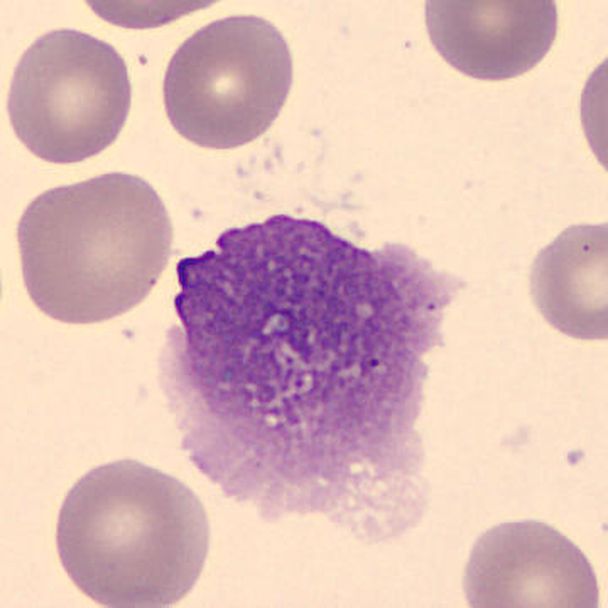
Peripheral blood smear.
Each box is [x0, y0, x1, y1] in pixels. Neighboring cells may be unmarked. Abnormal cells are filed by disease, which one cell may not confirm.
Lysed cell: [159, 212, 442, 529]